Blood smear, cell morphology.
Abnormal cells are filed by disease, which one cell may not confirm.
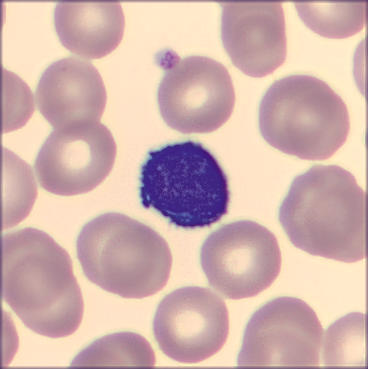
This is a lymphocyte.